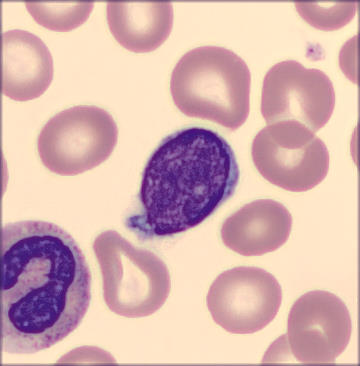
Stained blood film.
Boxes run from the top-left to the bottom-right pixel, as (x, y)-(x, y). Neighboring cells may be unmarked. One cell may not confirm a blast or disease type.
Neutrophil: (4, 220)-(77, 334)
Chronic lymphocytic leukemia cell: (126, 125)-(240, 239)